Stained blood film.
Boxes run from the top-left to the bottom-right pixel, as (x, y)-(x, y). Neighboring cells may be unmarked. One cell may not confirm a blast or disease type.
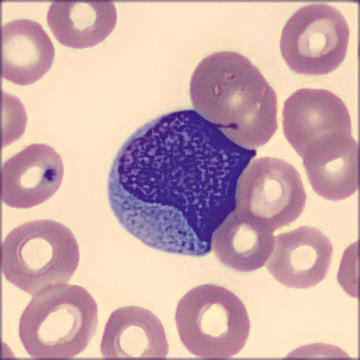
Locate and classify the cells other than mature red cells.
Myeloblast: (105, 108)-(255, 258)